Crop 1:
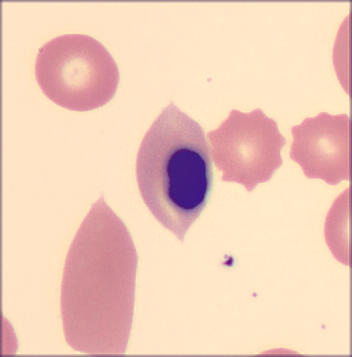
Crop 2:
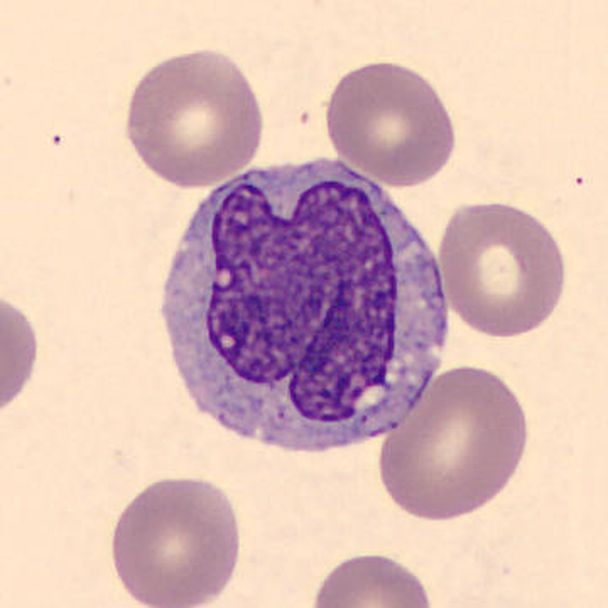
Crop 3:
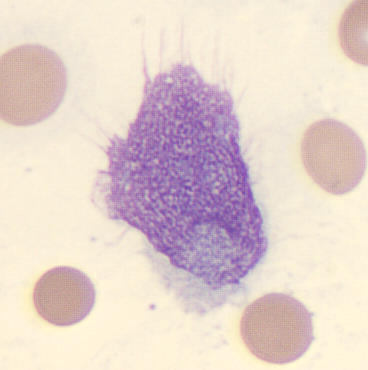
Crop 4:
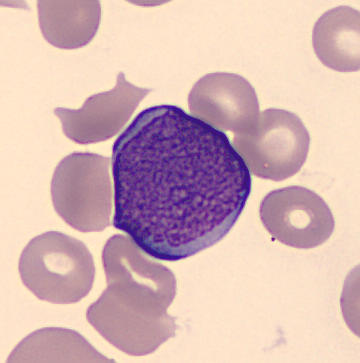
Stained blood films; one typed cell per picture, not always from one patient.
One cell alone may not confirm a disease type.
Crop 1: erythroblast
Crop 2: monocyte
Crop 3: lysed cell
Crop 4: myeloblast